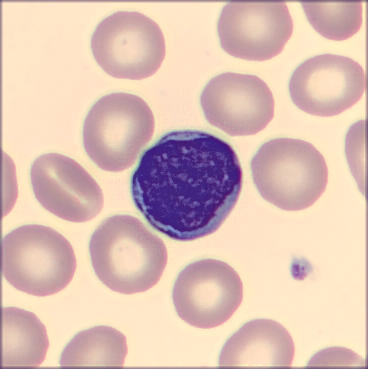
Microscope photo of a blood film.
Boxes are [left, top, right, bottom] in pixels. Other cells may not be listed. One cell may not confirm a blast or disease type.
Chronic lymphocytic leukemia cell: [129, 125, 243, 241]